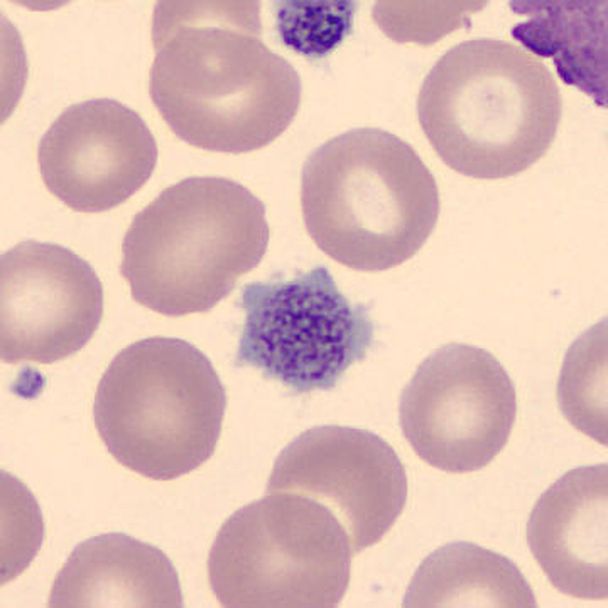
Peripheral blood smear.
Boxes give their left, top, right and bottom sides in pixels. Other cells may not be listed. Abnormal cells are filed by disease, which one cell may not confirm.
Giant platelet: left=241, top=268, right=338, bottom=380